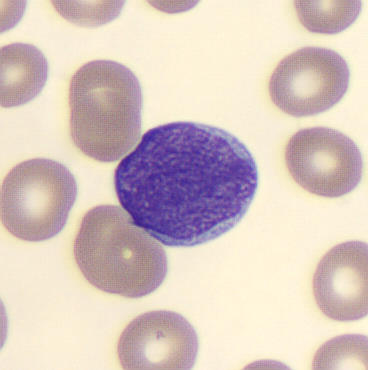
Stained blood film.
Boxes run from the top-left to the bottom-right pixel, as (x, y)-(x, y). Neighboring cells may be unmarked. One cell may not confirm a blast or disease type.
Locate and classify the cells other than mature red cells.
Myeloblast: (112, 117)-(263, 250)